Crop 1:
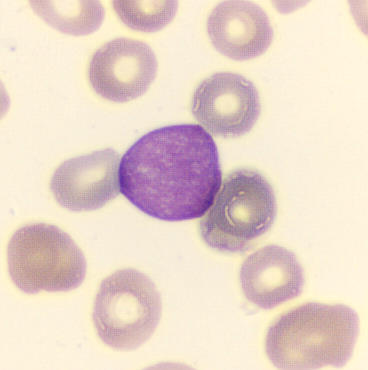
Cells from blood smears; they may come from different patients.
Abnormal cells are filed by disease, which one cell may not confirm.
Lymphoblast.
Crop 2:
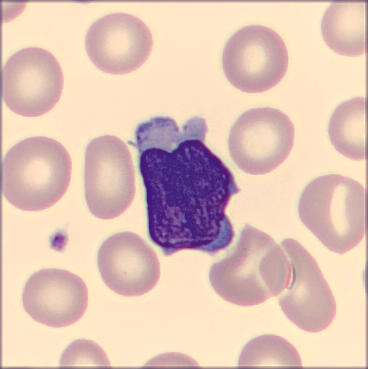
Sézary cell.
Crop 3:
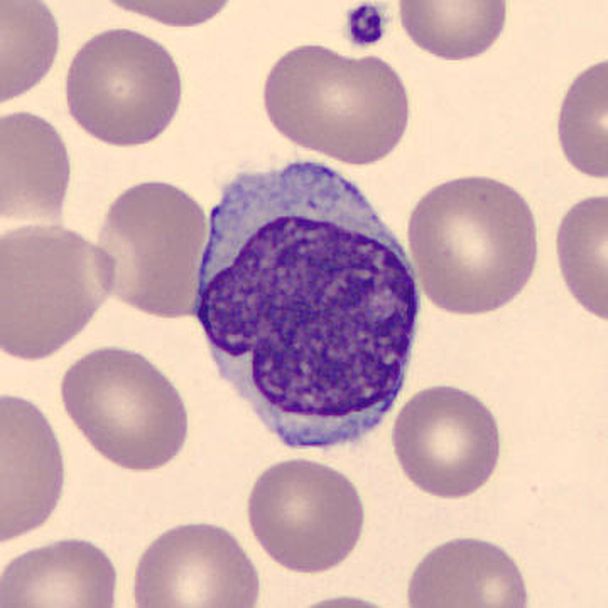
Marginal zone lymphoma cell.